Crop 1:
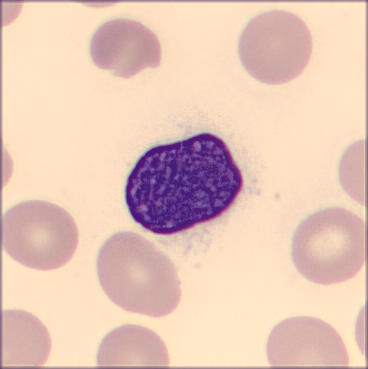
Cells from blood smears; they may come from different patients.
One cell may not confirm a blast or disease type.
Chronic lymphocytic leukemia cell.
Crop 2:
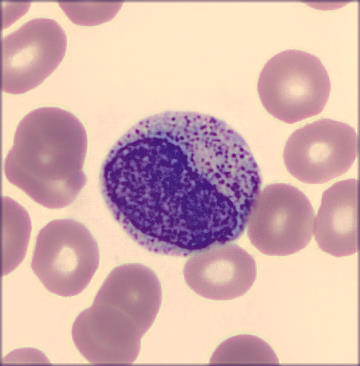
Metamyelocyte.
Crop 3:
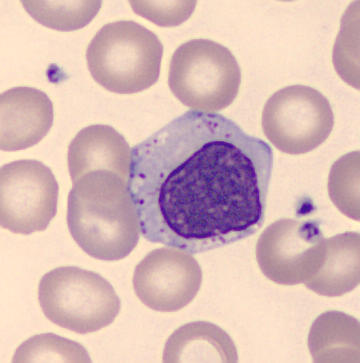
Large granular lymphocyte.
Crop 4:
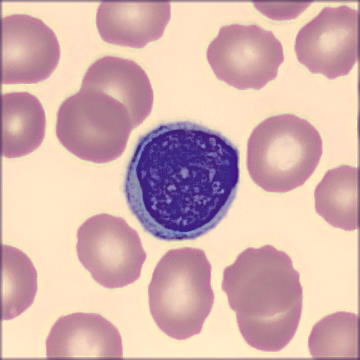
Chronic lymphocytic leukemia cell.
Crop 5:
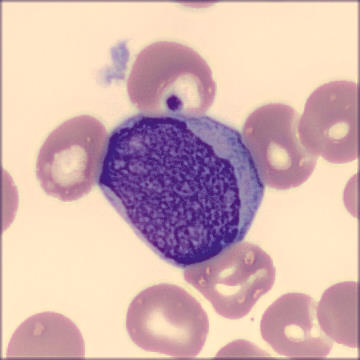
Undifferentiated blast.
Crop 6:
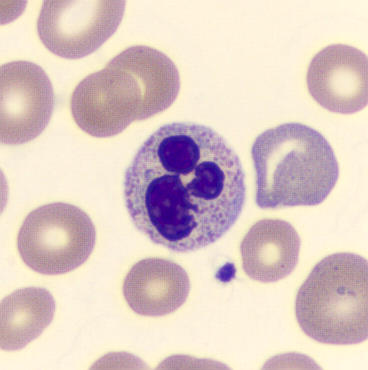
Neutrophil.